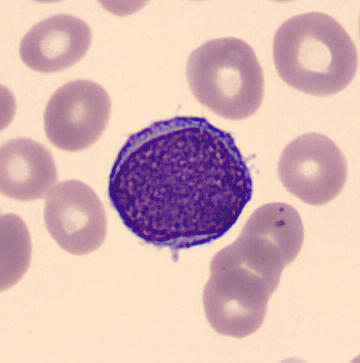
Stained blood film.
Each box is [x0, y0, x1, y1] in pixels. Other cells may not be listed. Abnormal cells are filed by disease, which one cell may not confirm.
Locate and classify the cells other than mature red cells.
Lymphoblast: [104, 114, 252, 251]